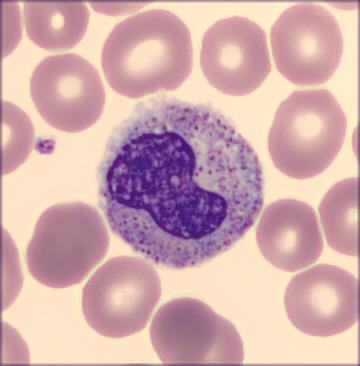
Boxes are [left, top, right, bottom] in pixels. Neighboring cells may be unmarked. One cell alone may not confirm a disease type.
Stained blood film.
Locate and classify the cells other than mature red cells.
Neutrophil: [94, 97, 266, 270]